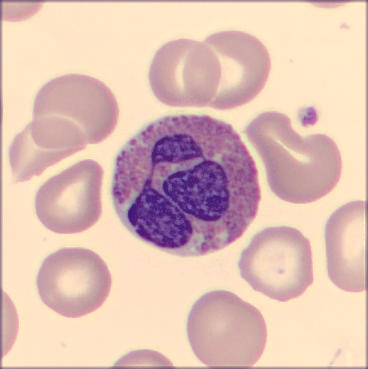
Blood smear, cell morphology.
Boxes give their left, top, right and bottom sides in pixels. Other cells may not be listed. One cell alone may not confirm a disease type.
Eosinophil: left=108, top=112, right=261, bottom=261